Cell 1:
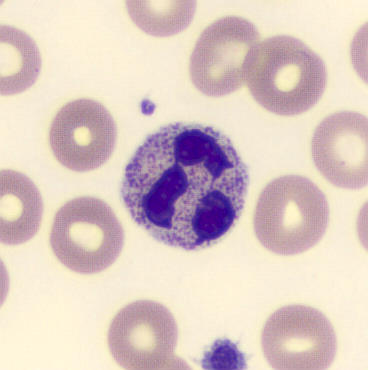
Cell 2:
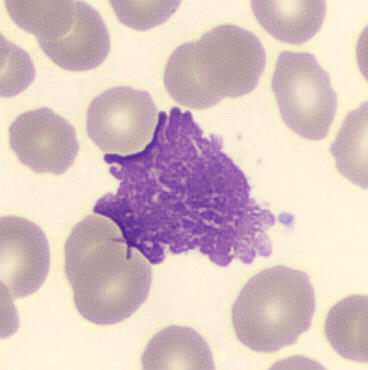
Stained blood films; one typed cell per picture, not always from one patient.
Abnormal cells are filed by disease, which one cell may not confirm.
Cell 1: neutrophil
Cell 2: lysed cell